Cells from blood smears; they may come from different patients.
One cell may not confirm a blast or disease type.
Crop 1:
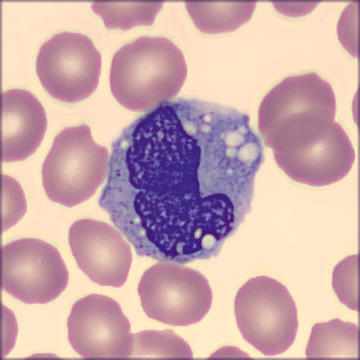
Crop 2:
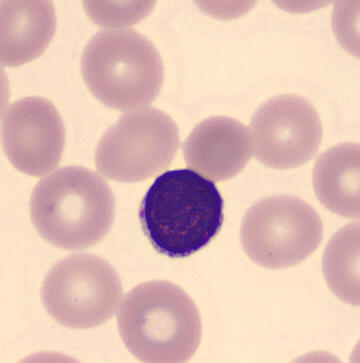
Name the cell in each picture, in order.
Crop 1: monocyte
Crop 2: lymphocyte